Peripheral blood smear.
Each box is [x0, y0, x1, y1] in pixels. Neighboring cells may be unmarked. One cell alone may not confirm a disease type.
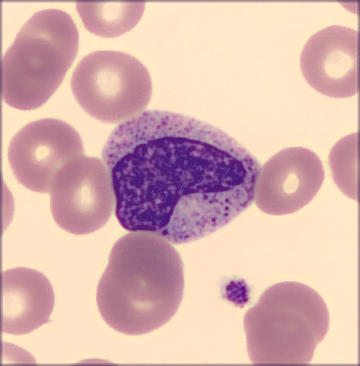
Metamyelocyte: [100, 105, 259, 245]